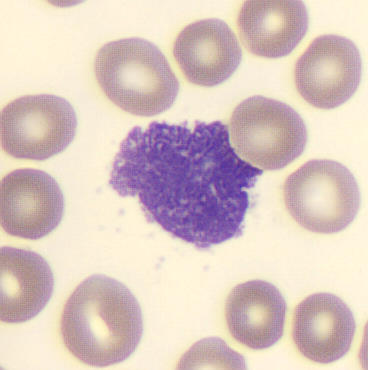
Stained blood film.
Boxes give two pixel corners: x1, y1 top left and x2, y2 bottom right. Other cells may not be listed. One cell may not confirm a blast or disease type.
Lysed cell: x1=106 y1=113 x2=263 y2=250